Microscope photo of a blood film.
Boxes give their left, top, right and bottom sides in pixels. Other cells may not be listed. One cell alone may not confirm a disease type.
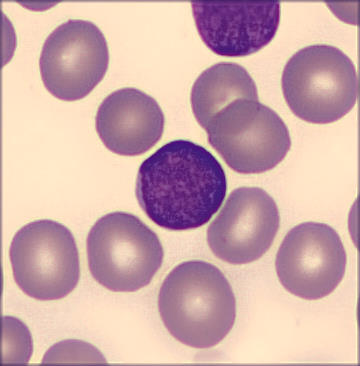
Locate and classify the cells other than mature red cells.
Follicular lymphoma cell: left=134, top=138, right=227, bottom=230
Follicular lymphoma cell: left=183, top=0, right=275, bottom=45